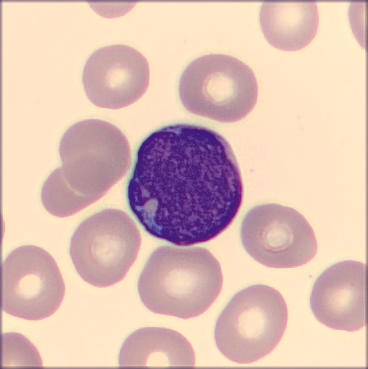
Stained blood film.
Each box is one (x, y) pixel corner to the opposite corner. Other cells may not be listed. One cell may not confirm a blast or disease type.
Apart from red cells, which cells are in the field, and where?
Lymphoblast: (126, 121) to (244, 246)